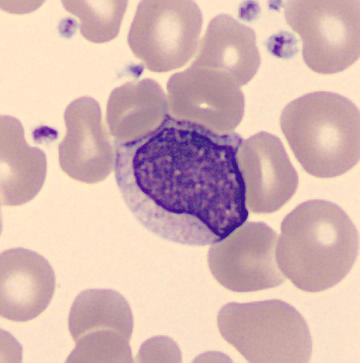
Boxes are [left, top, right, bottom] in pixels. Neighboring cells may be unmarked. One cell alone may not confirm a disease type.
Stained blood film.
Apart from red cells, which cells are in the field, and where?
Myelocyte: [113, 114, 252, 247]